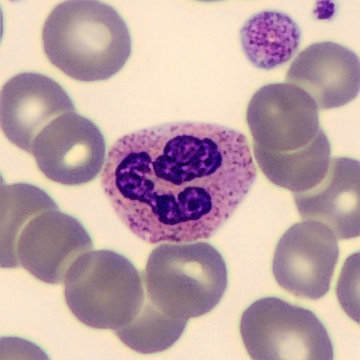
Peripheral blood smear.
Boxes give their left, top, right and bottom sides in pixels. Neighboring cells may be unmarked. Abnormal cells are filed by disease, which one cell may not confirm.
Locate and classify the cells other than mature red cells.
Neutrophil: left=100, top=117, right=256, bottom=247